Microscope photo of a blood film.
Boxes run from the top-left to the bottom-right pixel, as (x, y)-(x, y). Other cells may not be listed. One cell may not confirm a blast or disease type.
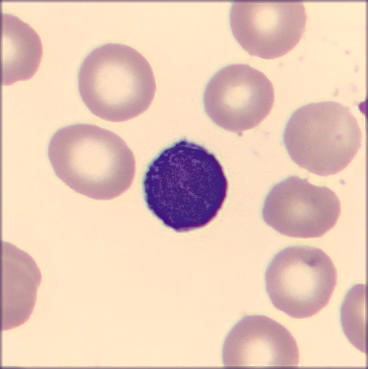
Chronic lymphocytic leukemia cell: (139, 137)-(228, 232)